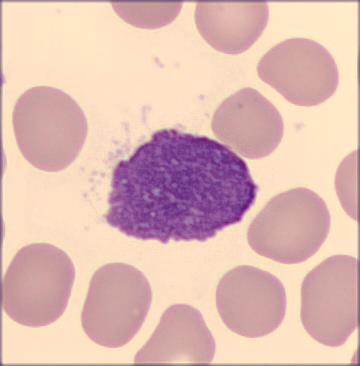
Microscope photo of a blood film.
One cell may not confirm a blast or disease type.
Lysed cell.